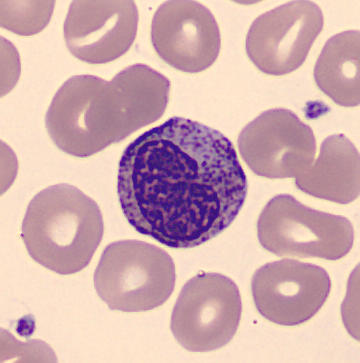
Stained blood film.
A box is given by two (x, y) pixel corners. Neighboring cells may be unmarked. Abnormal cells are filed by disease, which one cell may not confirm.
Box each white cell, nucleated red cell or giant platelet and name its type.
Metamyelocyte: (114, 115)-(249, 251)